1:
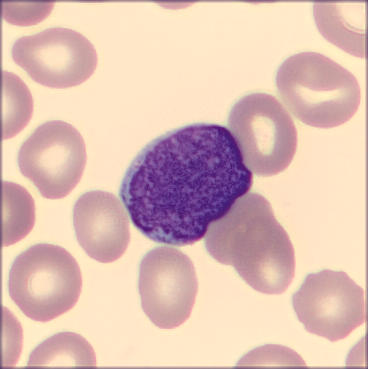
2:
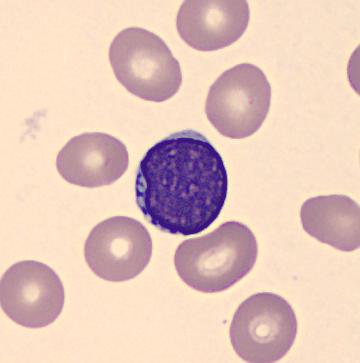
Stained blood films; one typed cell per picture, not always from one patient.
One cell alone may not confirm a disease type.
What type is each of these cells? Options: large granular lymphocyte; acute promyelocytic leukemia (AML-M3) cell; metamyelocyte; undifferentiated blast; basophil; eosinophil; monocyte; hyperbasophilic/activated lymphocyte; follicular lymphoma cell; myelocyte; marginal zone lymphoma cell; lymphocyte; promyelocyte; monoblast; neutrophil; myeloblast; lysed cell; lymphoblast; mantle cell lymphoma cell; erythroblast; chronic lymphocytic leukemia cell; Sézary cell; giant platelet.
1: lymphoblast
2: lymphocyte